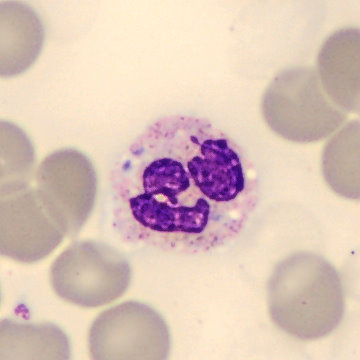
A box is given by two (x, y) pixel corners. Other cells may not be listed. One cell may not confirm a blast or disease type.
Peripheral blood smear.
(107, 113)-(262, 258): neutrophil